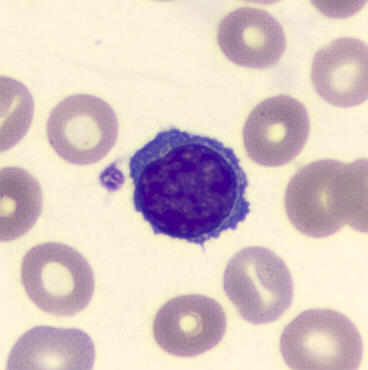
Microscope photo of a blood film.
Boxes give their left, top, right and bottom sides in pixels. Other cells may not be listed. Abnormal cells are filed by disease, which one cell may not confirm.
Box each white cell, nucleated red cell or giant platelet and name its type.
Lymphocyte: left=128, top=123, right=251, bottom=246